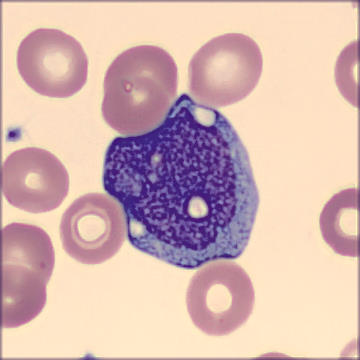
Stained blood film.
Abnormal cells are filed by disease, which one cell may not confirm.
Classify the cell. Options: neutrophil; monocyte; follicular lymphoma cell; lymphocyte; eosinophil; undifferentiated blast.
Undifferentiated blast.